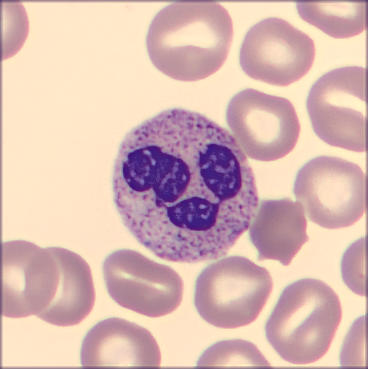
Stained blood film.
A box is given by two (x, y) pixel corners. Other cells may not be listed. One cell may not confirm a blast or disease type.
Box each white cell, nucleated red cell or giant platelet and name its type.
Neutrophil: (110, 107)-(259, 264)